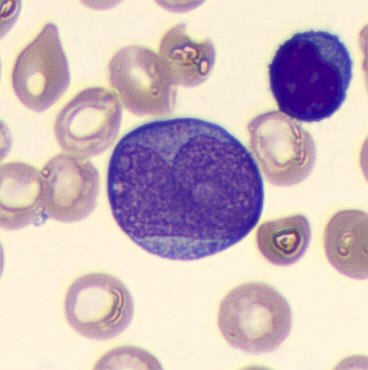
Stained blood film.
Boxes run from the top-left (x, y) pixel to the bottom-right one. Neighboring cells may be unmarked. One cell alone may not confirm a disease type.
Acute promyelocytic leukemia (AML-M3) cell: (102, 113) to (267, 264)
Lymphocyte: (260, 24) to (340, 128)